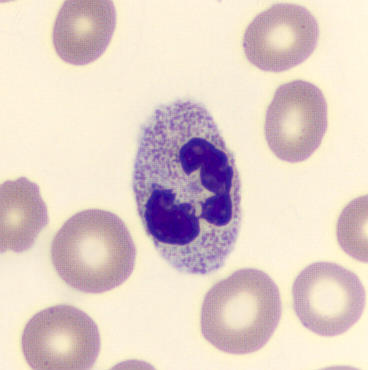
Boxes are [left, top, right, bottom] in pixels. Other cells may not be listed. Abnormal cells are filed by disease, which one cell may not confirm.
Peripheral blood smear.
Neutrophil: [129, 99, 246, 276]